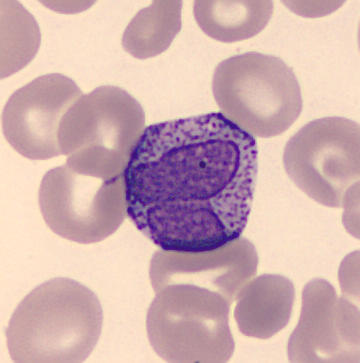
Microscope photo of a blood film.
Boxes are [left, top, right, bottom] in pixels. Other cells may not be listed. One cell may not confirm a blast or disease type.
Myelocyte: [122, 110, 258, 254]